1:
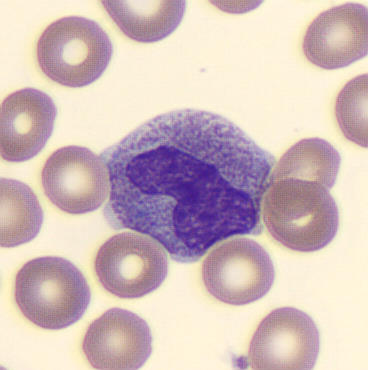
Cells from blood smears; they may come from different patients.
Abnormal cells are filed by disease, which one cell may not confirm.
Metamyelocyte.
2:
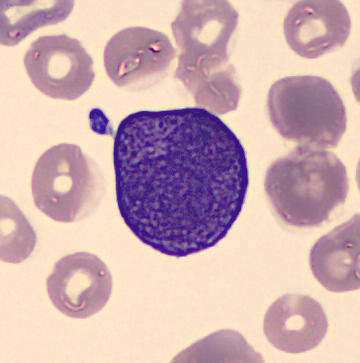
Acute promyelocytic leukemia (AML-M3) cell.
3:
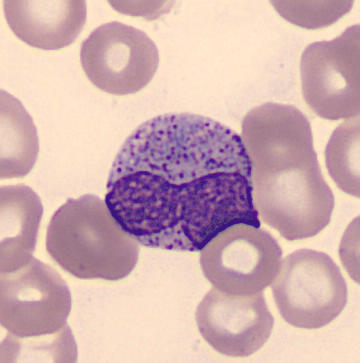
Metamyelocyte.
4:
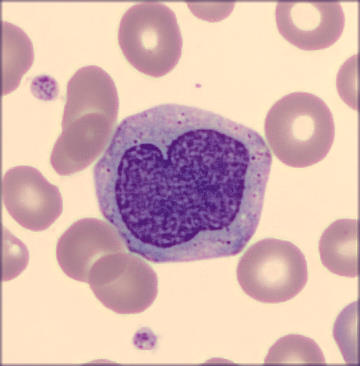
Monocyte.